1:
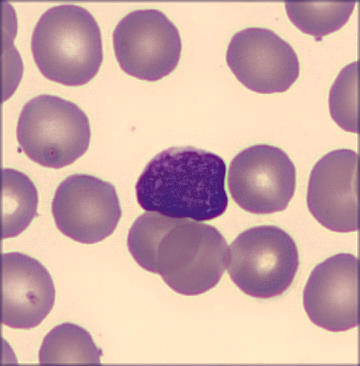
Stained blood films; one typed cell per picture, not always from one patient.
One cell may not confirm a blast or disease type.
Follicular lymphoma cell.
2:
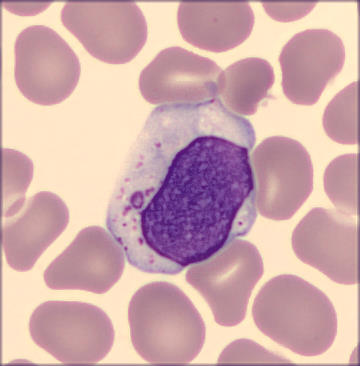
Large granular lymphocyte.
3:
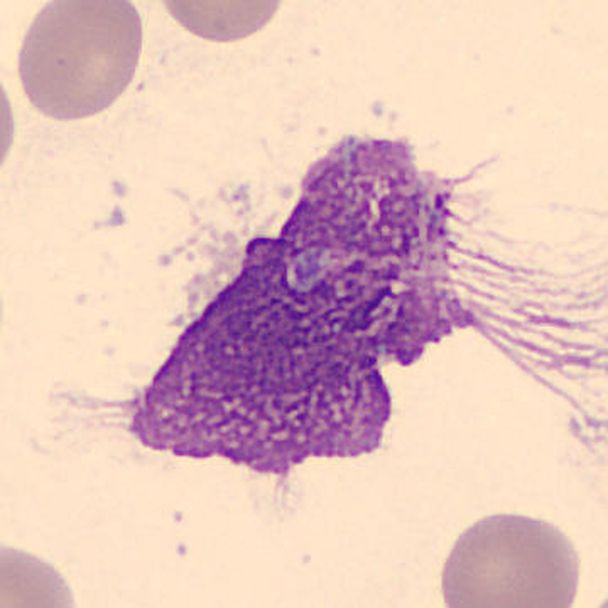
Lysed cell.